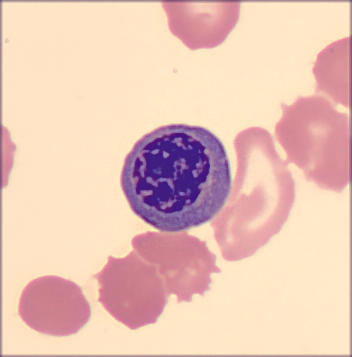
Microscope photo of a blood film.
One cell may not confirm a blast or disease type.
Cell type: erythroblast.